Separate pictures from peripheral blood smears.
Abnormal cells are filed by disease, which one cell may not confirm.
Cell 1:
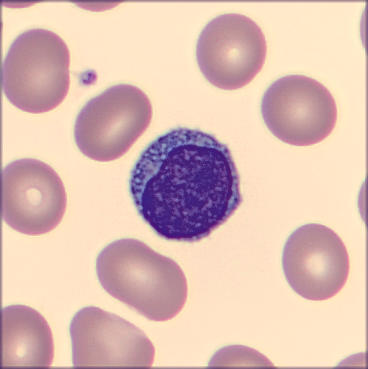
Hyperbasophilic/activated lymphocyte.
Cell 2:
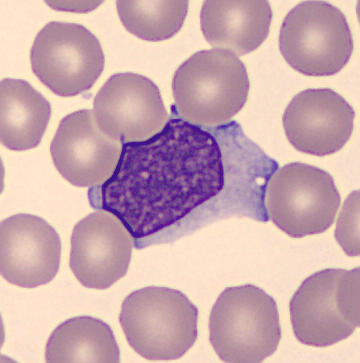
Hyperbasophilic/activated lymphocyte.